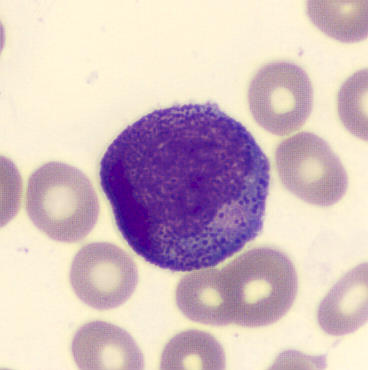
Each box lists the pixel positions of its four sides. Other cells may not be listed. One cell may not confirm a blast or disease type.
Peripheral blood smear.
left=96, top=99, right=274, bottom=274: promyelocyte